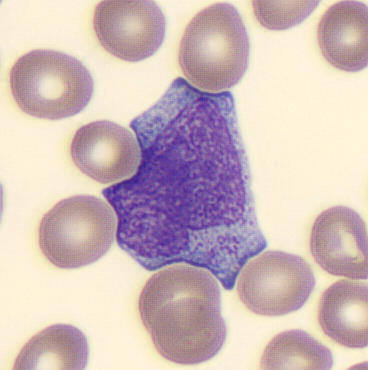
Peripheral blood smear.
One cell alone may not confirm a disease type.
Cell type: myeloblast.